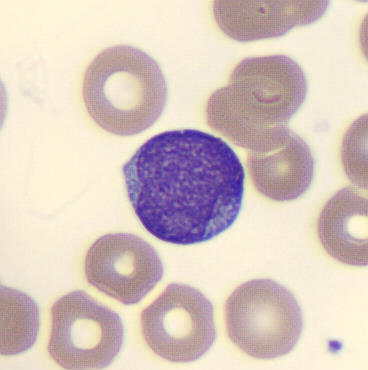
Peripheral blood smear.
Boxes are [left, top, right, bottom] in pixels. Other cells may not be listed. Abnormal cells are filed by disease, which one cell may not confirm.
Myeloblast: [121, 125, 249, 251]